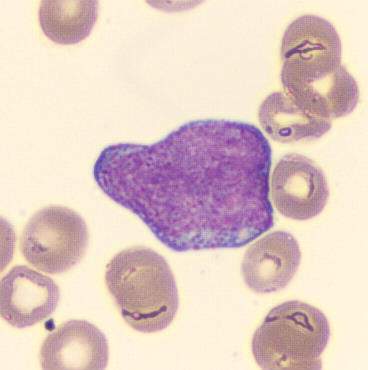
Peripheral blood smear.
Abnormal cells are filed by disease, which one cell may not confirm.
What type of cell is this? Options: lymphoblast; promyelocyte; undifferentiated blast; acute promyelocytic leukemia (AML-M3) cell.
The cell is an acute promyelocytic leukemia (AML-M3) cell.